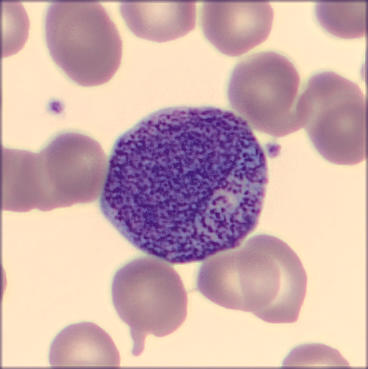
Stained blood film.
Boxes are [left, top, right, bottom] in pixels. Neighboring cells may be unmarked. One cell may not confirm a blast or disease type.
[98, 102, 267, 265]: myelocyte